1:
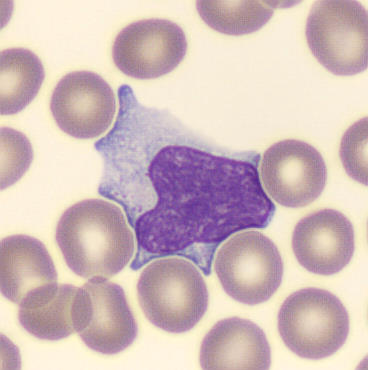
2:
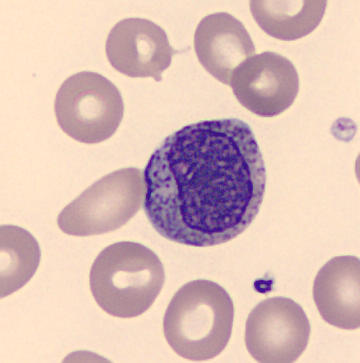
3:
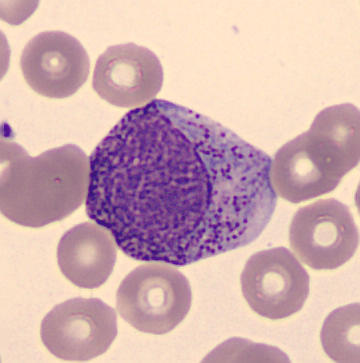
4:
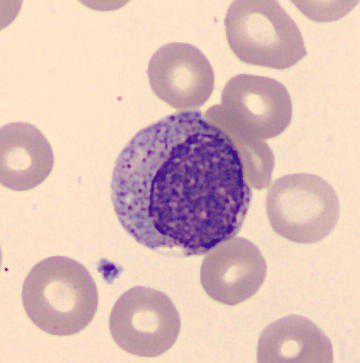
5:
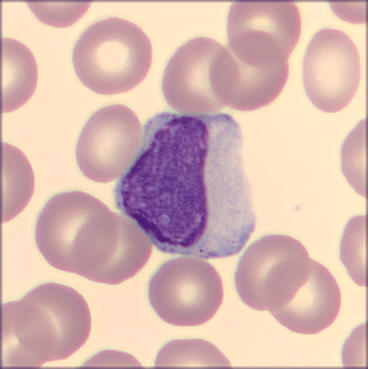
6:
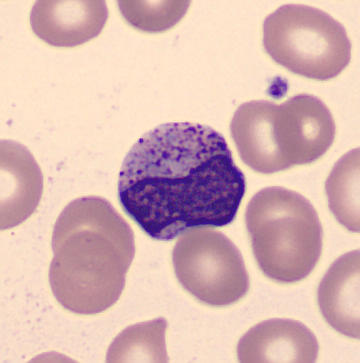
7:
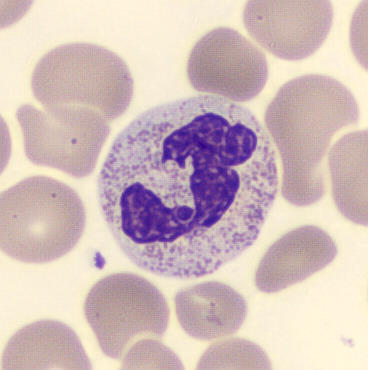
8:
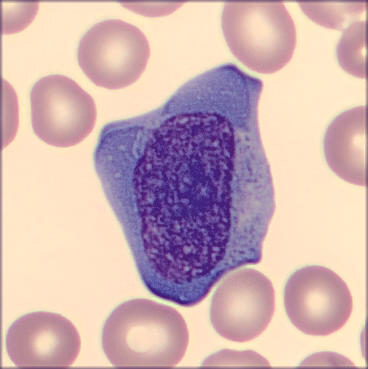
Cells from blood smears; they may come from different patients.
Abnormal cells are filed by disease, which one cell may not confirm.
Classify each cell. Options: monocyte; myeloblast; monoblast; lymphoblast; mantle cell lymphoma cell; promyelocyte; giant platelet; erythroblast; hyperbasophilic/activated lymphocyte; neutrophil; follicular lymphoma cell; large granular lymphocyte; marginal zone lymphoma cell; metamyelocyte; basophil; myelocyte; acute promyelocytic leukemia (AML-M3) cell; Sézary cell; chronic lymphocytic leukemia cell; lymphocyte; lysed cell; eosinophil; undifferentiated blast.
1: hyperbasophilic/activated lymphocyte
2: myelocyte
3: promyelocyte
4: myelocyte
5: hyperbasophilic/activated lymphocyte
6: metamyelocyte
7: neutrophil
8: hyperbasophilic/activated lymphocyte